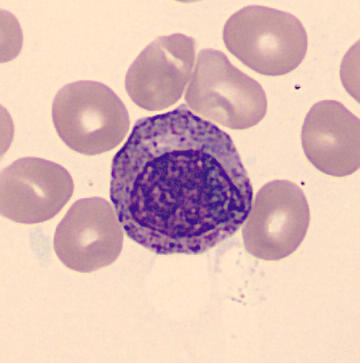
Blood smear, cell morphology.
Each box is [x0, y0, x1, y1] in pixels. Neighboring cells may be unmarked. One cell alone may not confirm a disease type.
[108, 104, 254, 255]: myelocyte